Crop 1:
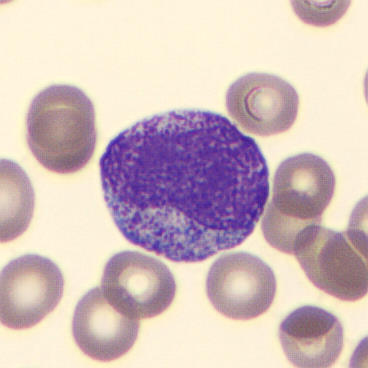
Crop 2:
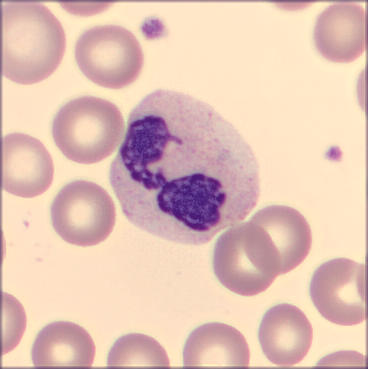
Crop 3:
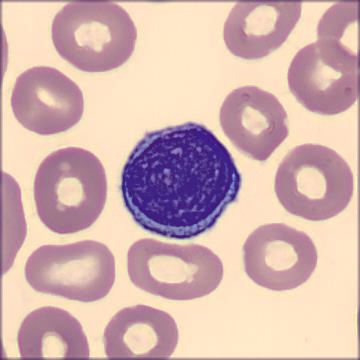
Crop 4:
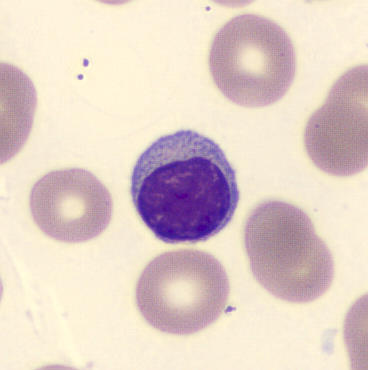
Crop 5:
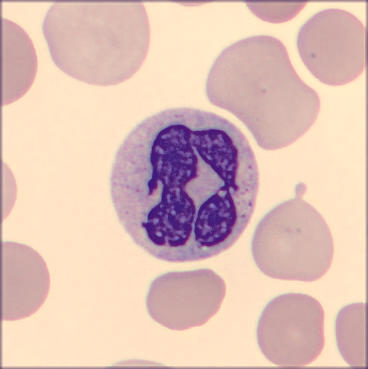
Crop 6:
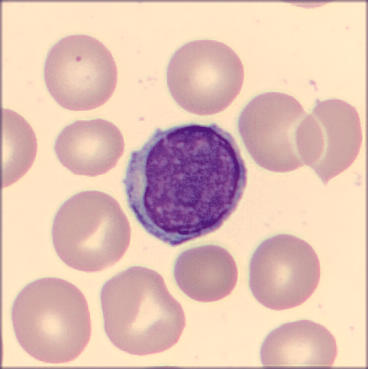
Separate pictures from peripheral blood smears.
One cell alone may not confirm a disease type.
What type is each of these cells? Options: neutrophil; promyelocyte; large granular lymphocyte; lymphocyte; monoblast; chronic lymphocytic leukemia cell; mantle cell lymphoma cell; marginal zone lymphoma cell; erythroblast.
Crop 1: promyelocyte
Crop 2: neutrophil
Crop 3: mantle cell lymphoma cell
Crop 4: lymphocyte
Crop 5: neutrophil
Crop 6: lymphocyte